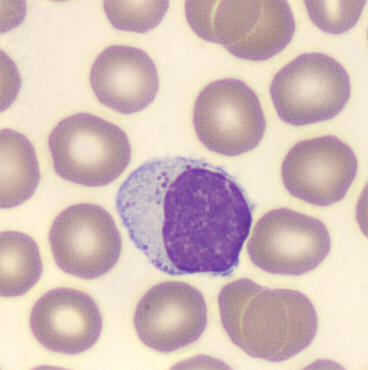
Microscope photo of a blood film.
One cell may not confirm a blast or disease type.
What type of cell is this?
This is a large granular lymphocyte.